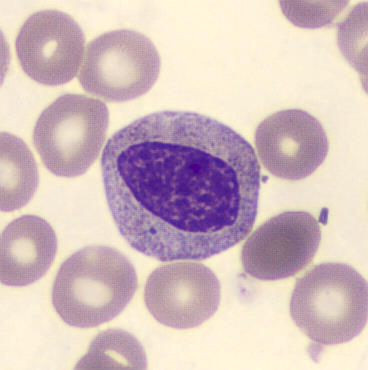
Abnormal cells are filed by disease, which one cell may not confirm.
Peripheral blood smear.
Classified as a myelocyte.